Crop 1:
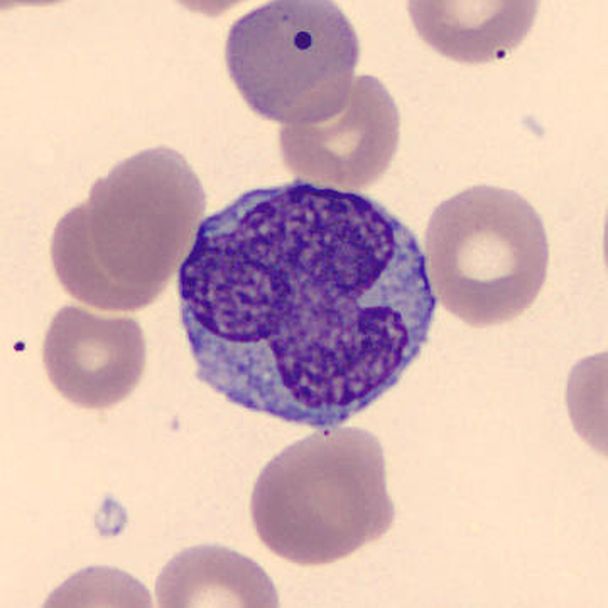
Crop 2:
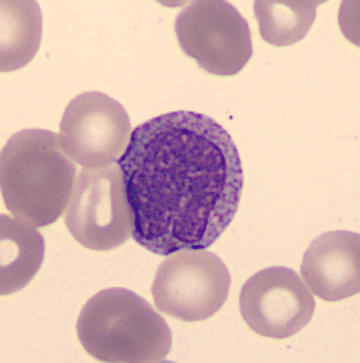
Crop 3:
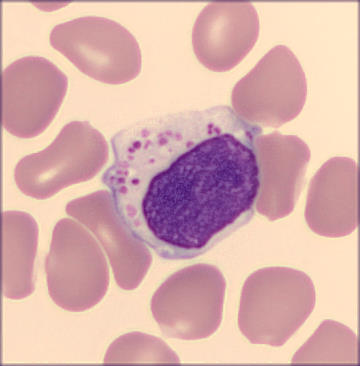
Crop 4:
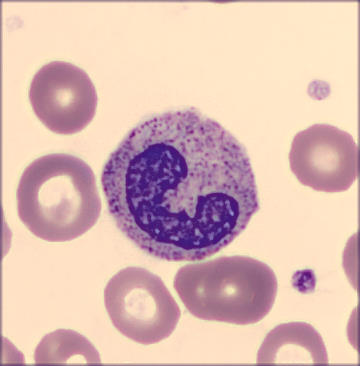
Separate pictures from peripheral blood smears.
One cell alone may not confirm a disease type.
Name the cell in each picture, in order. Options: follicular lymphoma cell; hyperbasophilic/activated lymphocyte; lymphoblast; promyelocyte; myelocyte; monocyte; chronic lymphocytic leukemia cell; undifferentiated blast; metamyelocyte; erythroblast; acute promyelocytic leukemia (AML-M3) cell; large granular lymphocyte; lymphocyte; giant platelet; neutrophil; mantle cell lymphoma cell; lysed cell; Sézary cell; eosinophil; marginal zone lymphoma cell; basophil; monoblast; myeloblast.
Crop 1: monoblast
Crop 2: myelocyte
Crop 3: large granular lymphocyte
Crop 4: neutrophil